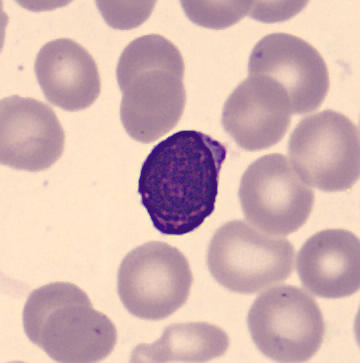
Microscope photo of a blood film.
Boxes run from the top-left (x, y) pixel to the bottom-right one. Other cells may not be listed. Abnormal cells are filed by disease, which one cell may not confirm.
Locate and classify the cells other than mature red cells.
Sézary cell: (136, 128) to (225, 236)